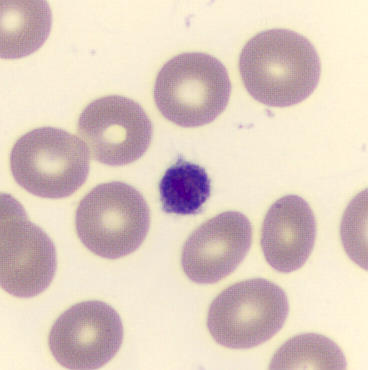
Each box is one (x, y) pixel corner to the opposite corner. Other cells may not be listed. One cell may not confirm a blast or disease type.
Microscope photo of a blood film.
(156, 158) to (212, 216): giant platelet